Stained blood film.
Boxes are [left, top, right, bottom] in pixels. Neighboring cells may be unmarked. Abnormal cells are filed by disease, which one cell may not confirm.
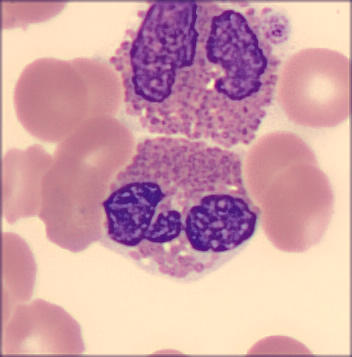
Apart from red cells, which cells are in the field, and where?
Eosinophil: [98, 134, 259, 284]
Eosinophil: [114, 2, 283, 150]